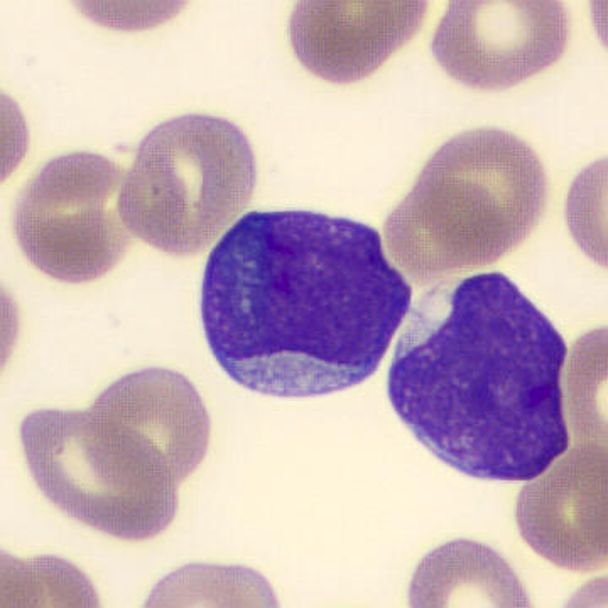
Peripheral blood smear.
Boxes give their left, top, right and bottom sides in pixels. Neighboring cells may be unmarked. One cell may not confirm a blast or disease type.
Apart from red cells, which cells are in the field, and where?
Myeloblast: left=198, top=202, right=410, bottom=403
Myeloblast: left=385, top=267, right=571, bottom=486